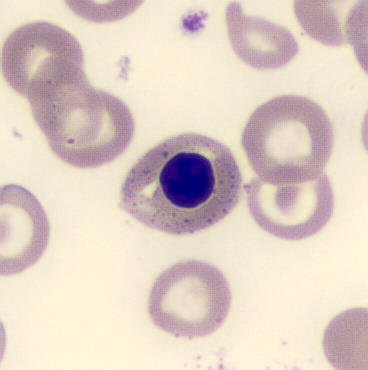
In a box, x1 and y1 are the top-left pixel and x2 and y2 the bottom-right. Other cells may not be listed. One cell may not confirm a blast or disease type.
Blood smear, cell morphology.
Erythroblast: x1=120 y1=130 x2=242 y2=237